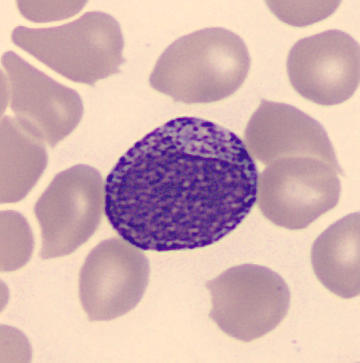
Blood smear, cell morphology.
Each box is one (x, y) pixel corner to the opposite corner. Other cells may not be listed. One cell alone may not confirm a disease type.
Promyelocyte: (102, 114) to (259, 255)